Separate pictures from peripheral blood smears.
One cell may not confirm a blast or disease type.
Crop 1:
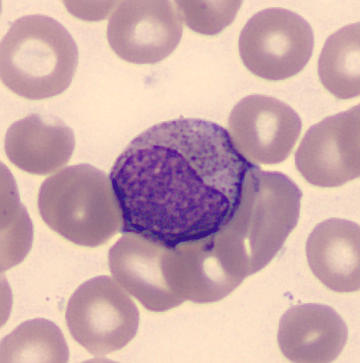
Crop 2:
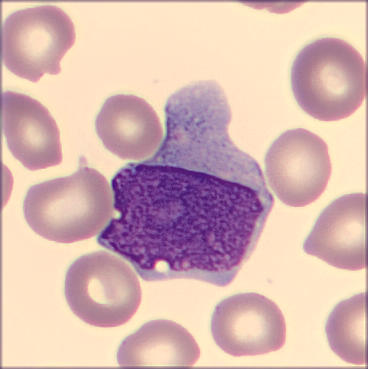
Crop 1: myelocyte
Crop 2: myeloblast